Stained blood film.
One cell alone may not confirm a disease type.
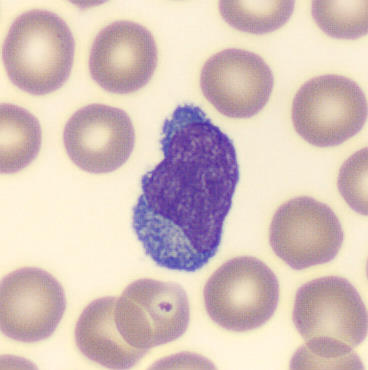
This is a hyperbasophilic/activated lymphocyte.